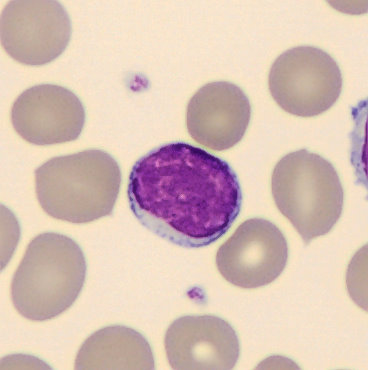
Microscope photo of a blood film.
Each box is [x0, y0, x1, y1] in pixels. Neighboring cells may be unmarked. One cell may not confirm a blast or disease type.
Chronic lymphocytic leukemia cell: [125, 137, 244, 250]
Chronic lymphocytic leukemia cell: [346, 78, 367, 203]